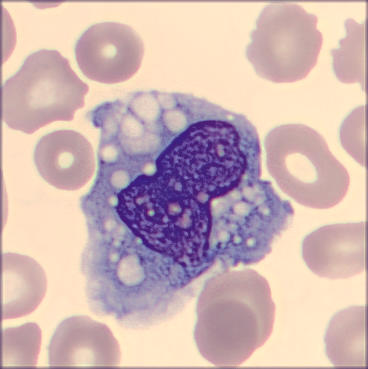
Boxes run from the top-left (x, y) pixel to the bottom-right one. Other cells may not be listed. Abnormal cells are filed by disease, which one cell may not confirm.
Peripheral blood smear.
Monocyte: (79, 86) to (287, 330)